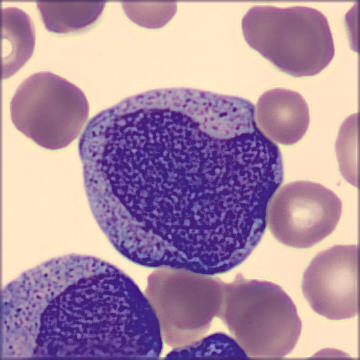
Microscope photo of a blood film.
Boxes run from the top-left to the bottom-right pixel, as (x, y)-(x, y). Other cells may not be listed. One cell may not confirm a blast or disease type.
Acute promyelocytic leukemia (AML-M3) cell: (2, 244)-(137, 360)
Acute promyelocytic leukemia (AML-M3) cell: (80, 83)-(283, 279)